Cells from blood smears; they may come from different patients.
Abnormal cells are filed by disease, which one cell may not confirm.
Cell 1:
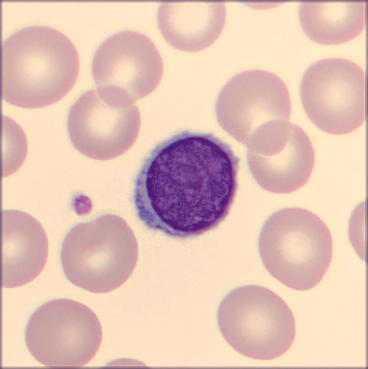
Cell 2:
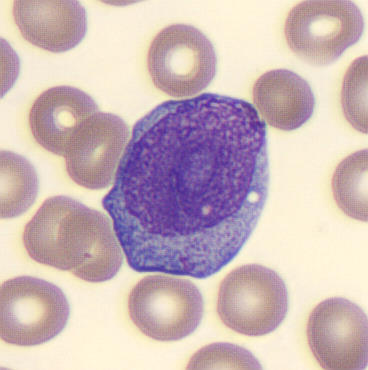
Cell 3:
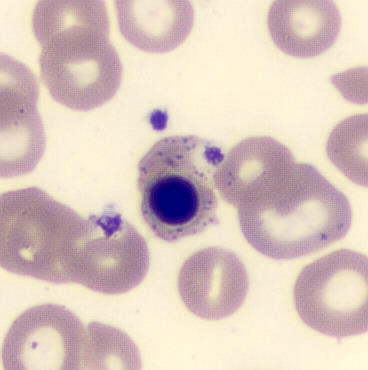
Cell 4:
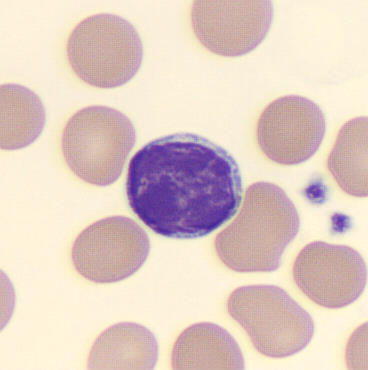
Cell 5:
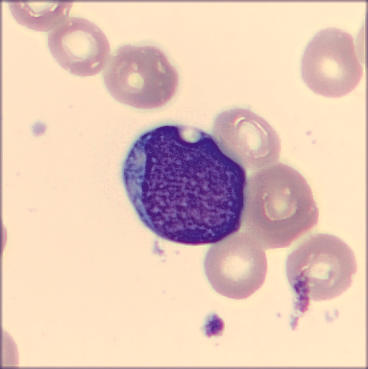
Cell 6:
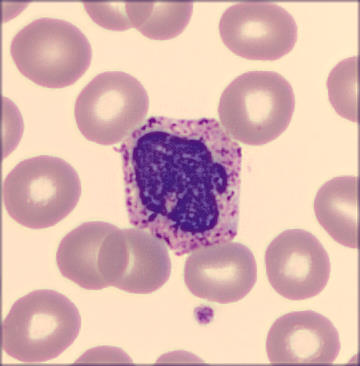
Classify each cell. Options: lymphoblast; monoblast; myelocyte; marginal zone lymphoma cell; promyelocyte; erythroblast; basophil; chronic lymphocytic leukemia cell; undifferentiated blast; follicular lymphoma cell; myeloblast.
Cell 1: marginal zone lymphoma cell
Cell 2: myeloblast
Cell 3: erythroblast
Cell 4: chronic lymphocytic leukemia cell
Cell 5: lymphoblast
Cell 6: basophil